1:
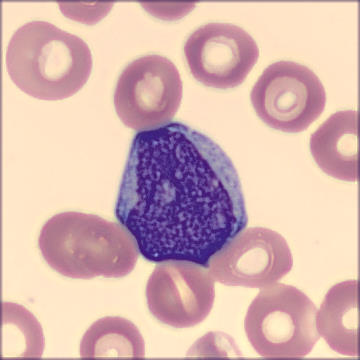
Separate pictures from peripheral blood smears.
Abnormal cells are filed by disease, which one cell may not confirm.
Undifferentiated blast.
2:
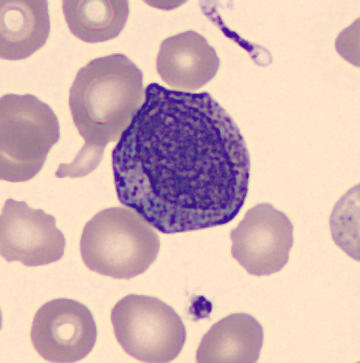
Myelocyte.
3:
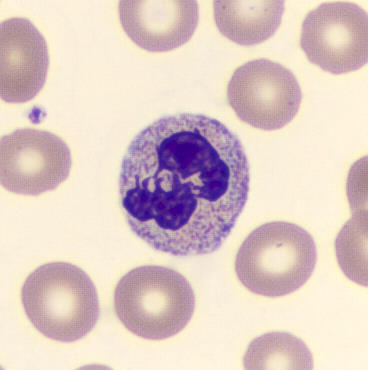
Neutrophil.
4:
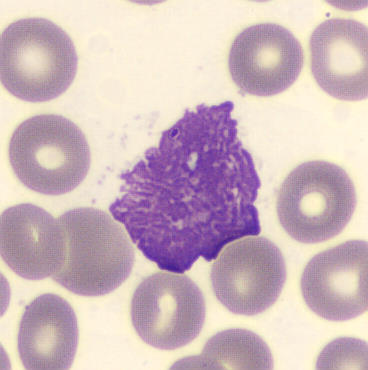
Lysed cell.
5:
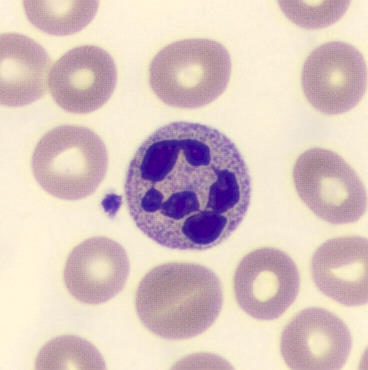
Neutrophil.
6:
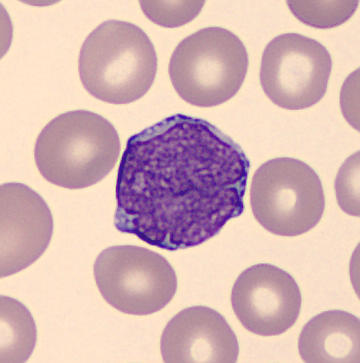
Lymphoblast.